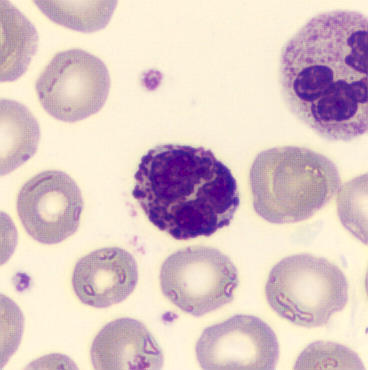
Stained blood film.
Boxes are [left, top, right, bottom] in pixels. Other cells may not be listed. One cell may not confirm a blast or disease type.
Basophil: [129, 139, 242, 241]